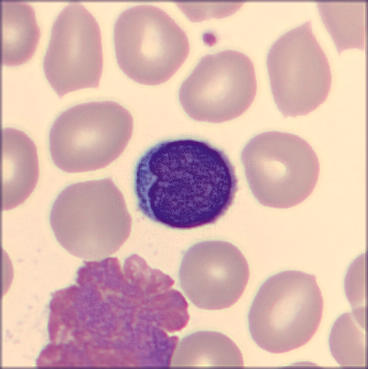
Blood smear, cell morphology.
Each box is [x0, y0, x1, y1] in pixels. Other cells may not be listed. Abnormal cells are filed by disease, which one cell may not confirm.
Lysed cell: [21, 251, 207, 369]
Chronic lymphocytic leukemia cell: [130, 134, 238, 232]